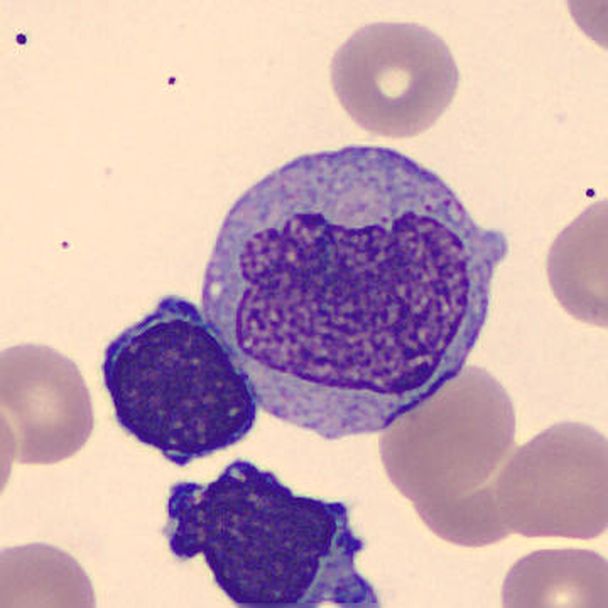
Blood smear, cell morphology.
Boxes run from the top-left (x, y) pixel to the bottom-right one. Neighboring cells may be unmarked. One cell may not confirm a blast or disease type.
(162, 456) to (378, 608): lymphocyte
(201, 142) to (506, 441): monoblast